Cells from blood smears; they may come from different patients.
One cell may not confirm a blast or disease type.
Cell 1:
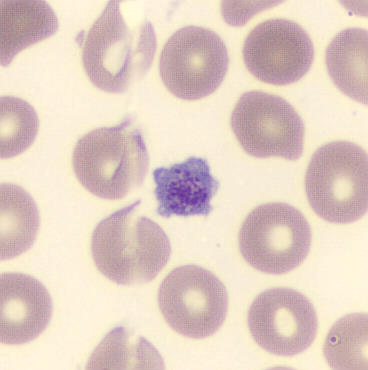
Giant platelet.
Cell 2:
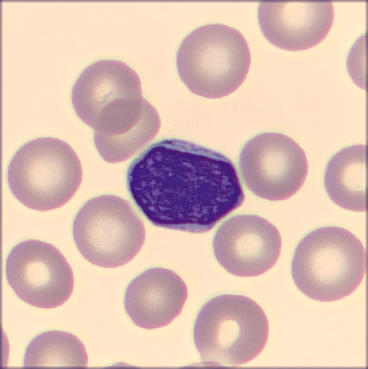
Chronic lymphocytic leukemia cell.